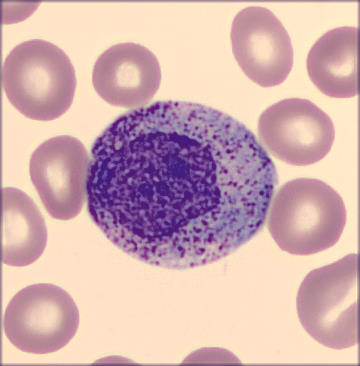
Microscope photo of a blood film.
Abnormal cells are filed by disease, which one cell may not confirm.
Classified as a promyelocyte.